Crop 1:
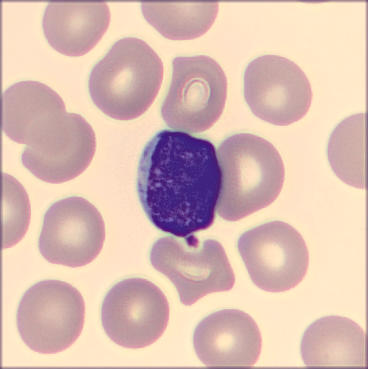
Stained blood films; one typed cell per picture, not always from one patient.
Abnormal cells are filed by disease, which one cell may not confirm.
Chronic lymphocytic leukemia cell.
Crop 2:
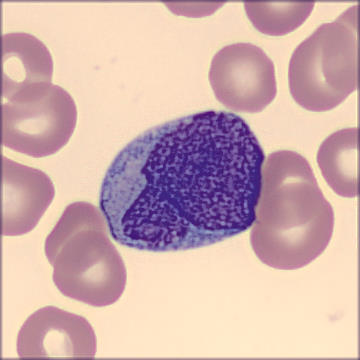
Myeloblast.
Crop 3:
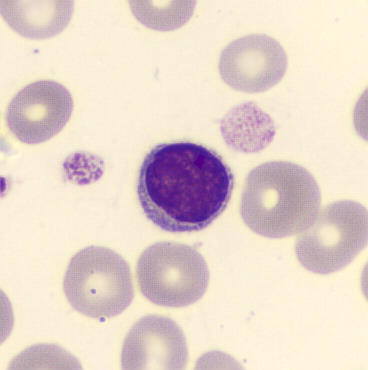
Lymphocyte.